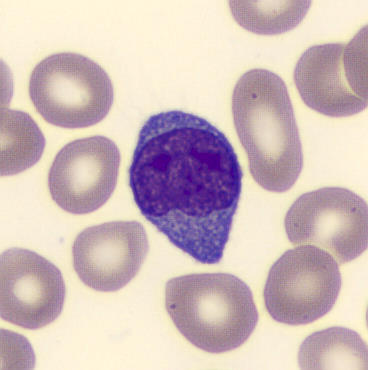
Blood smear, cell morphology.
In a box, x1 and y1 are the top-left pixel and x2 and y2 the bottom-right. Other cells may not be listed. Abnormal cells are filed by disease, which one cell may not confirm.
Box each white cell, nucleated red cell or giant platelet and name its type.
Hyperbasophilic/activated lymphocyte: x1=126 y1=106 x2=247 y2=267